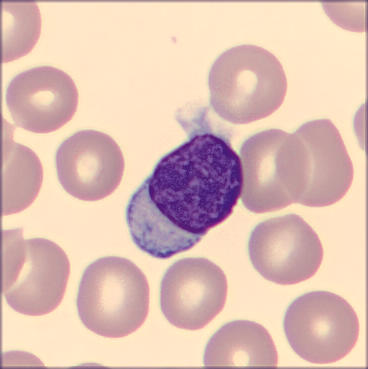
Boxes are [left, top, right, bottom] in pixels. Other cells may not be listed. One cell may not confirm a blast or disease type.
Blood smear, cell morphology.
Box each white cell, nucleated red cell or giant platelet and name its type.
Chronic lymphocytic leukemia cell: [125, 107, 244, 260]